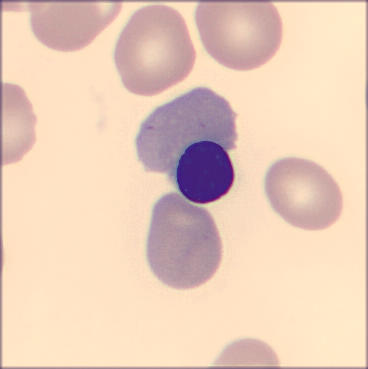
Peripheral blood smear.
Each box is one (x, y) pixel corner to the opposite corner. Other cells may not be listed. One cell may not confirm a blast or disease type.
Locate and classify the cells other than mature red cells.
Erythroblast: (136, 85) to (238, 203)